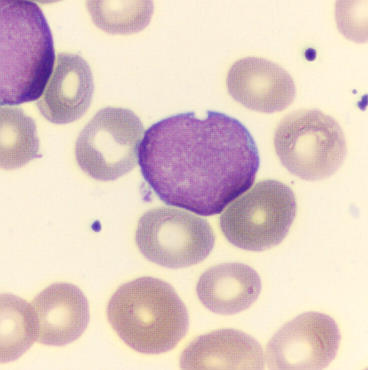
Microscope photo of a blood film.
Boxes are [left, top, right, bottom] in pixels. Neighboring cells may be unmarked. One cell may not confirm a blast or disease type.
Lymphoblast: [137, 105, 259, 215]